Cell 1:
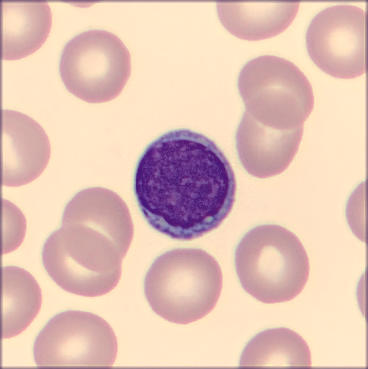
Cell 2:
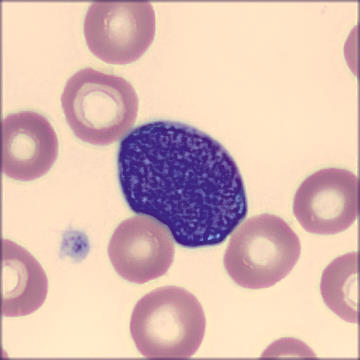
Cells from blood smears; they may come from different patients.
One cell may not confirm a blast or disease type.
Cell 1: lymphocyte
Cell 2: undifferentiated blast